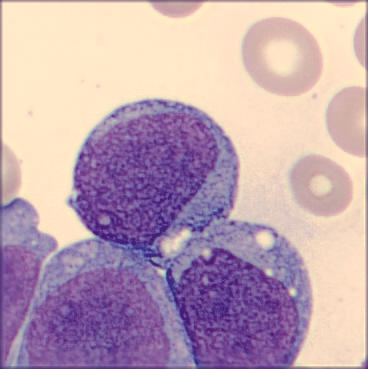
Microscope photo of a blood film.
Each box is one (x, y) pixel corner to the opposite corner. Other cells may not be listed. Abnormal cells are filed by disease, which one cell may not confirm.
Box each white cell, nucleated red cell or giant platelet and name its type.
Monoblast: (28, 246) to (168, 369)
Monoblast: (66, 94) to (240, 259)
Monoblast: (168, 217) to (316, 366)
3 cells are marked: monoblast (3).